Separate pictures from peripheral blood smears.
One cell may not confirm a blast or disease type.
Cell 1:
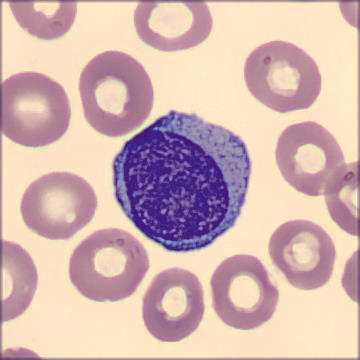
Mantle cell lymphoma cell.
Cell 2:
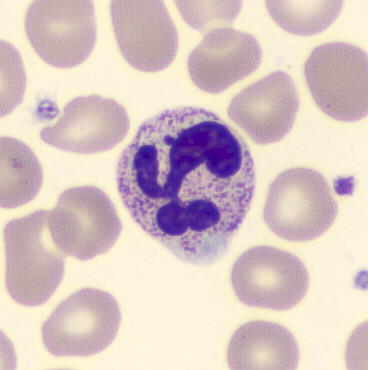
Neutrophil.
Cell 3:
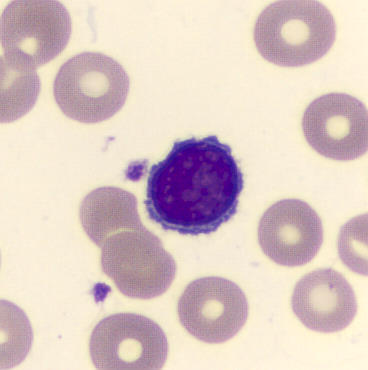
Lymphocyte.
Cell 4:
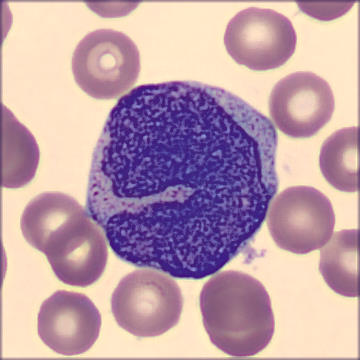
Acute promyelocytic leukemia (AML-M3) cell.
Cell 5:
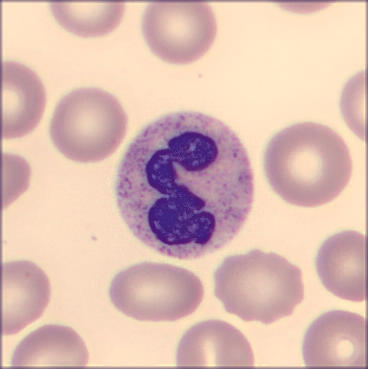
Neutrophil.
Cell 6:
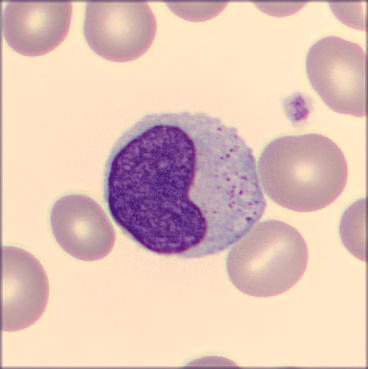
Large granular lymphocyte.
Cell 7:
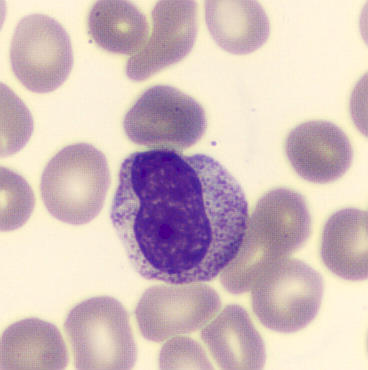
Metamyelocyte.
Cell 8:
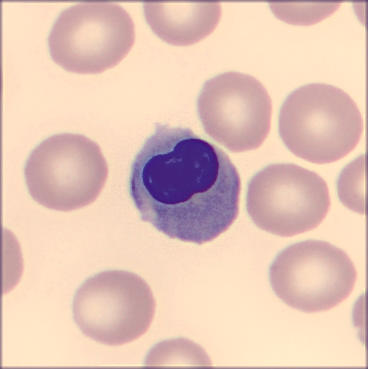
Erythroblast.